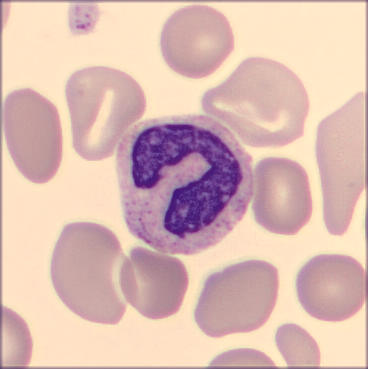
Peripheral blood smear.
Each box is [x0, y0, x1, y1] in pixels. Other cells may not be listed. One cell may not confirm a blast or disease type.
Neutrophil: [113, 114, 253, 258]